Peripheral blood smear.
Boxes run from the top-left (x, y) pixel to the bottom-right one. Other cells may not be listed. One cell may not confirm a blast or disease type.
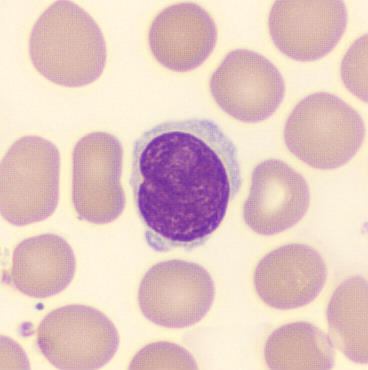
Sézary cell: (129, 115) to (242, 251)